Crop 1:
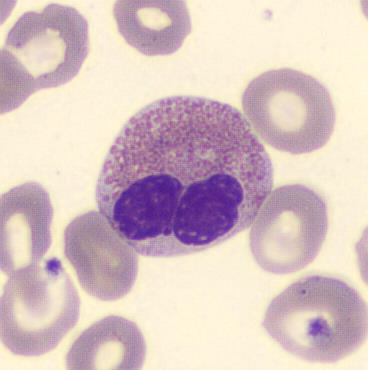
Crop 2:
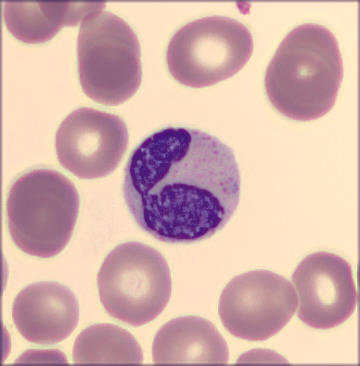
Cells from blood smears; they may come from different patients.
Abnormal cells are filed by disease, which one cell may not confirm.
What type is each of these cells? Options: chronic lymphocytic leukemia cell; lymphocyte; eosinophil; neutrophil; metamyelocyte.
Crop 1: eosinophil
Crop 2: neutrophil